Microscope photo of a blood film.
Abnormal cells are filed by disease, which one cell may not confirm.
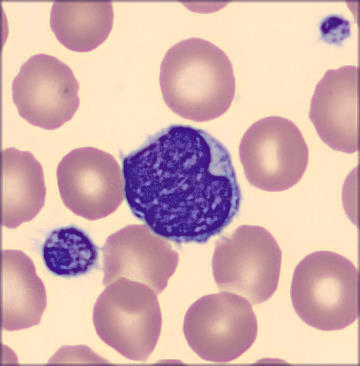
The cell is a follicular lymphoma cell.